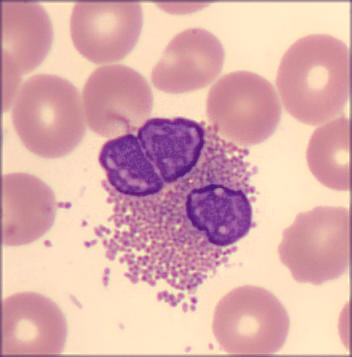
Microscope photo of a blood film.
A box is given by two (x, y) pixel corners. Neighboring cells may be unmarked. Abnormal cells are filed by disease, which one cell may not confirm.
Eosinophil: (96, 114)-(255, 311)